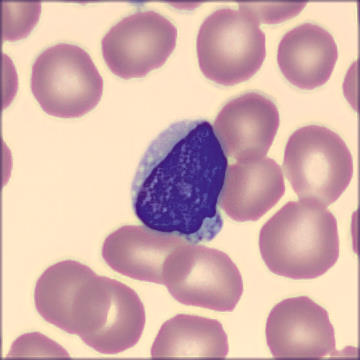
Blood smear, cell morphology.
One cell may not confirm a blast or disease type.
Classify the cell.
This is a chronic lymphocytic leukemia cell.